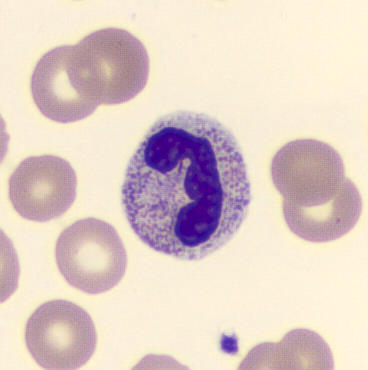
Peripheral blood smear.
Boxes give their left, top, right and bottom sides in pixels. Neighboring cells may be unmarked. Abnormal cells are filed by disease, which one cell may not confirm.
left=118, top=106, right=254, bottom=261: neutrophil